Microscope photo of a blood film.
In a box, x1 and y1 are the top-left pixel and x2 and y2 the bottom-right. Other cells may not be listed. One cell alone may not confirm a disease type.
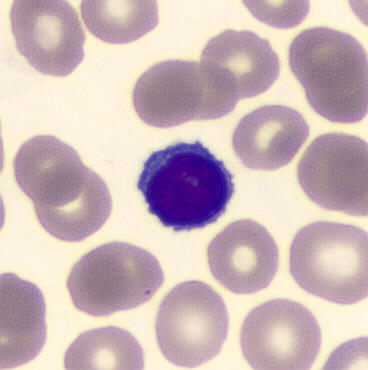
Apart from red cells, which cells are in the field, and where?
Lymphocyte: x1=136 y1=136 x2=237 y2=232